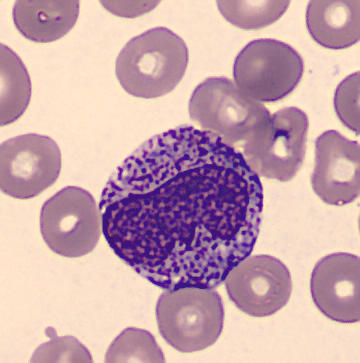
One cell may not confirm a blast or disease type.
Peripheral blood smear.
Metamyelocyte.